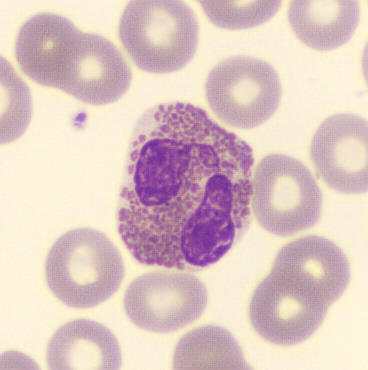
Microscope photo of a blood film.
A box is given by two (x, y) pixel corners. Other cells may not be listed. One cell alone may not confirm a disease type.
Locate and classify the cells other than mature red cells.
Eosinophil: (114, 101)-(258, 274)